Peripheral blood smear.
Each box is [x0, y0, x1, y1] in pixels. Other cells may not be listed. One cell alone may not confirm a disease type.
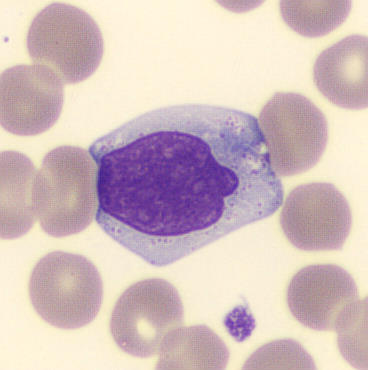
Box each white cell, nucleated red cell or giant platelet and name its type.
Hyperbasophilic/activated lymphocyte: [82, 98, 277, 268]